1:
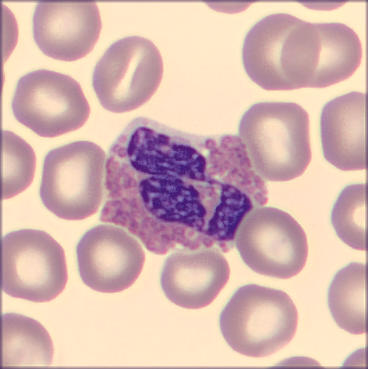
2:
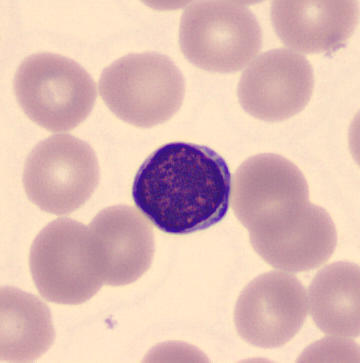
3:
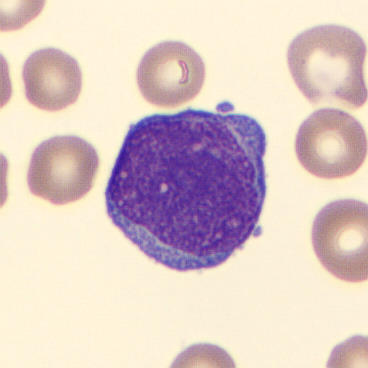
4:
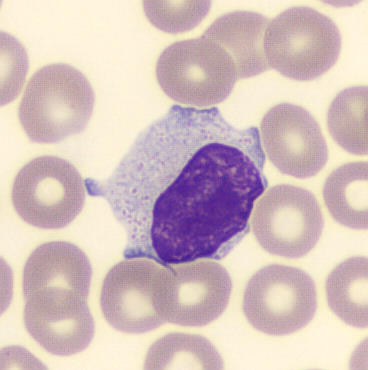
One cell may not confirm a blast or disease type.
Separate pictures from peripheral blood smears.
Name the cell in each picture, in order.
1: eosinophil
2: chronic lymphocytic leukemia cell
3: acute promyelocytic leukemia (AML-M3) cell
4: hyperbasophilic/activated lymphocyte